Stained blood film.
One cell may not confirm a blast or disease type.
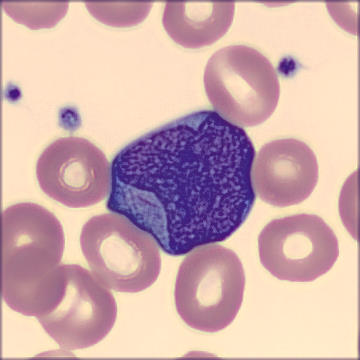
This is a myeloblast.